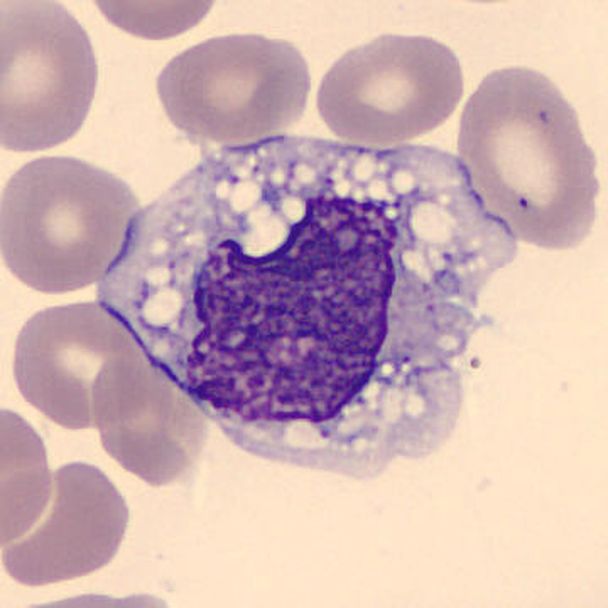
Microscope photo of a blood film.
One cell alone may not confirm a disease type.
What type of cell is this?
Monocyte.